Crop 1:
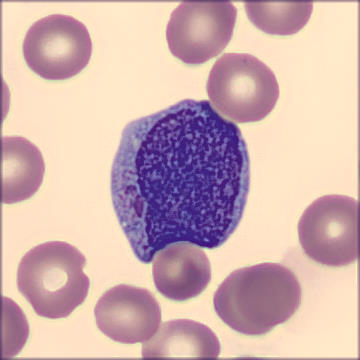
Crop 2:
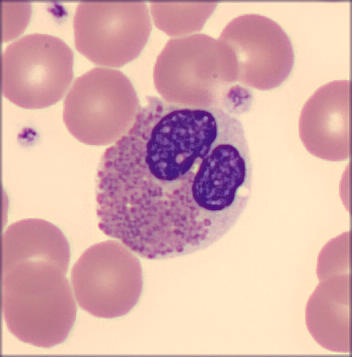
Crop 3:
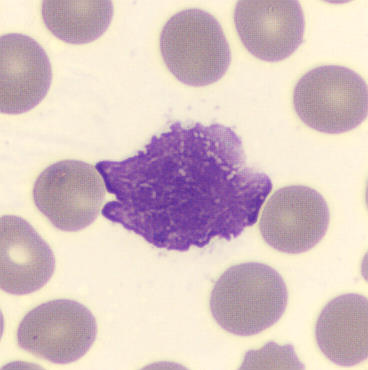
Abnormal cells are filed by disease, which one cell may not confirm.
Cells from blood smears; they may come from different patients.
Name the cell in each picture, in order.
Crop 1: acute promyelocytic leukemia (AML-M3) cell
Crop 2: eosinophil
Crop 3: lysed cell